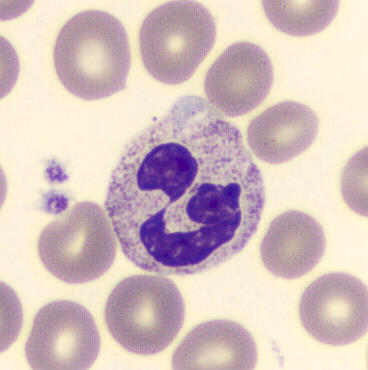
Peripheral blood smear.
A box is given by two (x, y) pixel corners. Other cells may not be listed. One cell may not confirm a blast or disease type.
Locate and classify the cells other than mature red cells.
Neutrophil: (102, 95)-(267, 279)